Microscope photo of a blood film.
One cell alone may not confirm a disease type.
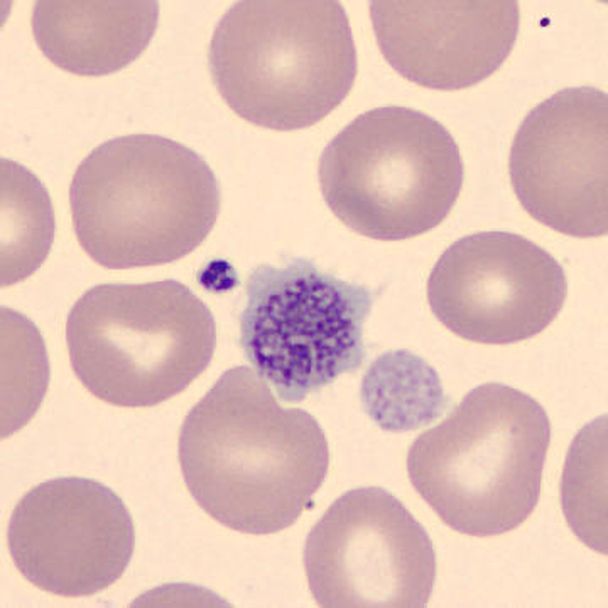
The cell is a giant platelet.